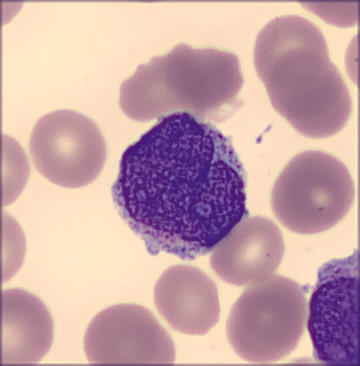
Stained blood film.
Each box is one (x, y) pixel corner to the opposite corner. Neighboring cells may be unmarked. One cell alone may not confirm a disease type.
Acute promyelocytic leukemia (AML-M3) cell: (109, 112) to (247, 260)